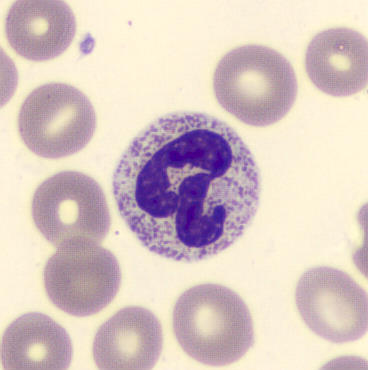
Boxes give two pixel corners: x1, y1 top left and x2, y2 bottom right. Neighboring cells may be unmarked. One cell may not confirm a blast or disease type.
Stained blood film.
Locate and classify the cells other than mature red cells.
Neutrophil: x1=110 y1=108 x2=263 y2=265